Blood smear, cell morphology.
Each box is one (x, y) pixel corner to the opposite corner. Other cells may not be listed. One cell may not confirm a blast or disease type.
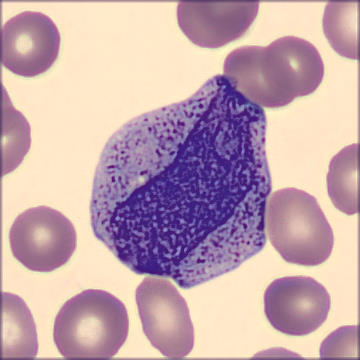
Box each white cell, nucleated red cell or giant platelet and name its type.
Acute promyelocytic leukemia (AML-M3) cell: (88, 75) to (269, 292)